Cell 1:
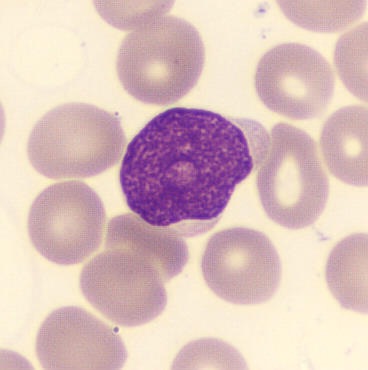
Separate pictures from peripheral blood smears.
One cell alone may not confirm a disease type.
Myeloblast.
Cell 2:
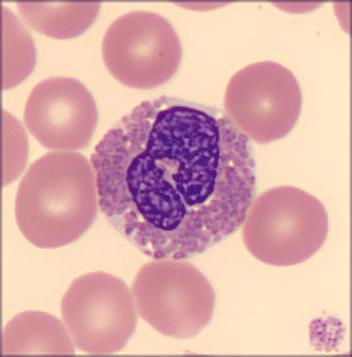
Eosinophil.
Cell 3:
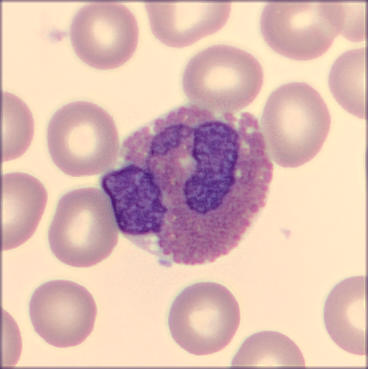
Eosinophil.